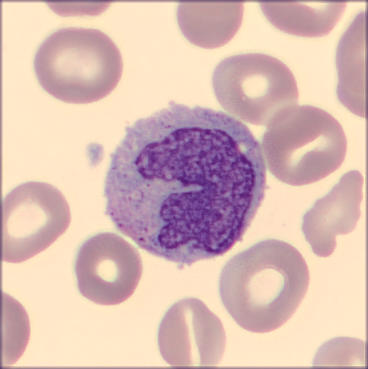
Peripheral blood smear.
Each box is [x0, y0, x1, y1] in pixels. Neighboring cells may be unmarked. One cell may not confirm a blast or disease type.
[104, 101, 267, 266]: monocyte